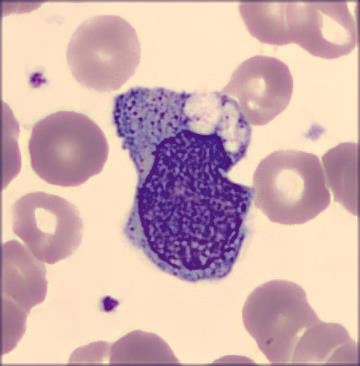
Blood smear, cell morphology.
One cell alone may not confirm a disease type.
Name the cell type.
Monocyte.